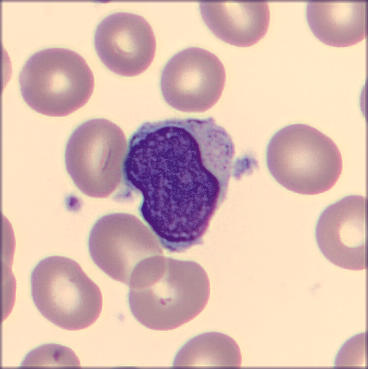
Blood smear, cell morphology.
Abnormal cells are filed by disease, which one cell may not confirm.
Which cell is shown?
The cell is a lymphocyte.